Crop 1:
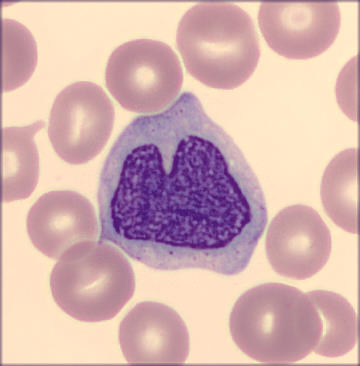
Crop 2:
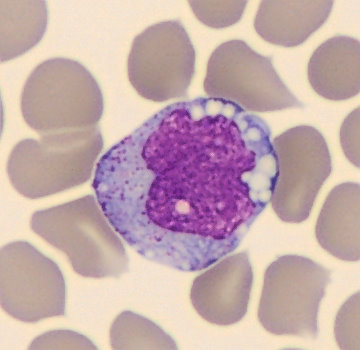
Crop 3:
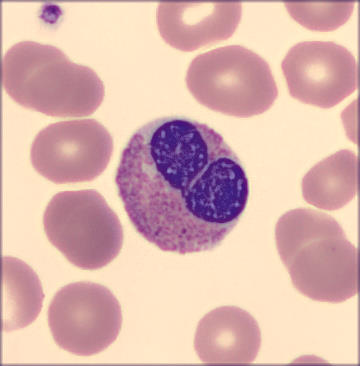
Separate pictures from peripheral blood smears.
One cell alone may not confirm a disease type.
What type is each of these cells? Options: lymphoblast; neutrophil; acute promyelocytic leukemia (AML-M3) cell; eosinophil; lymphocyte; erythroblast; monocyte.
Crop 1: monocyte
Crop 2: monocyte
Crop 3: eosinophil